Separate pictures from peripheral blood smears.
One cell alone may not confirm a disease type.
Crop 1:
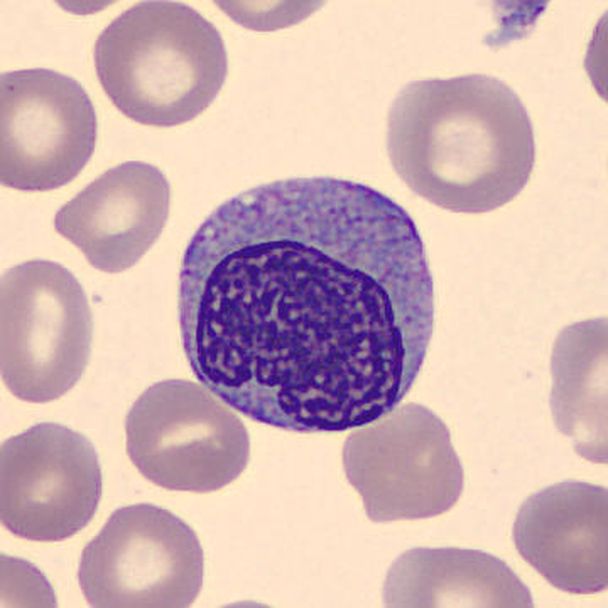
Monocyte.
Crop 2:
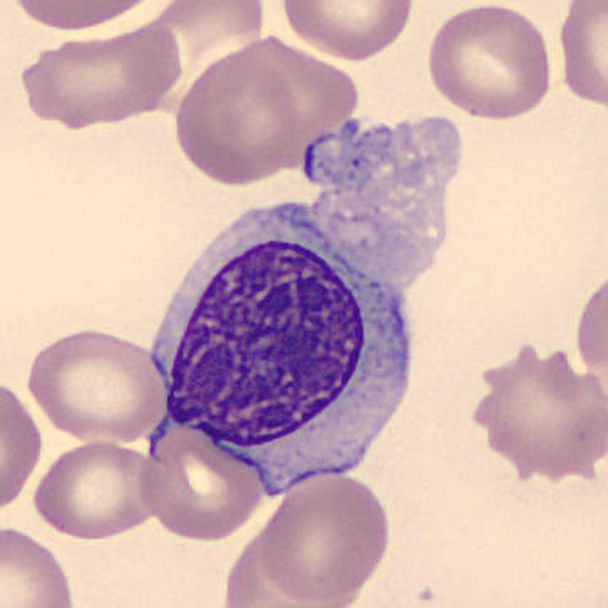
Myeloblast.